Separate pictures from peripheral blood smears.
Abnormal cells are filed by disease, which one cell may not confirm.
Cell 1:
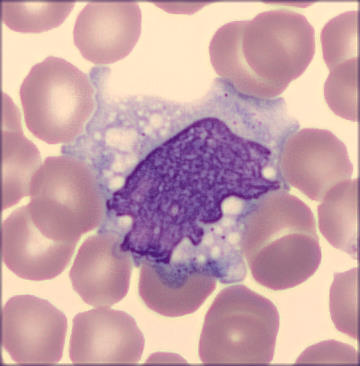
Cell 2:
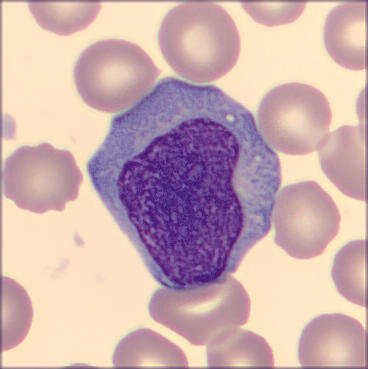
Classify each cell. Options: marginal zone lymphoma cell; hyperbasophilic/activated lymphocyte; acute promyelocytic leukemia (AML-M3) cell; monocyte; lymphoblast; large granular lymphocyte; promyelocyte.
Cell 1: monocyte
Cell 2: hyperbasophilic/activated lymphocyte